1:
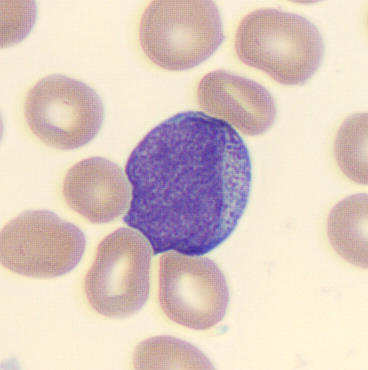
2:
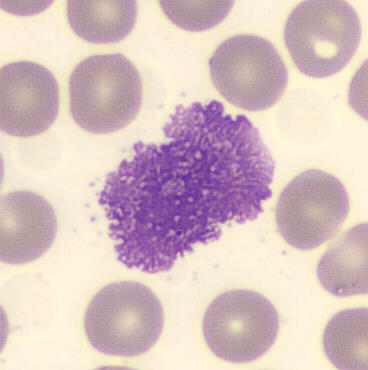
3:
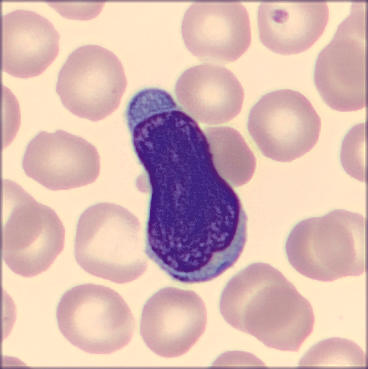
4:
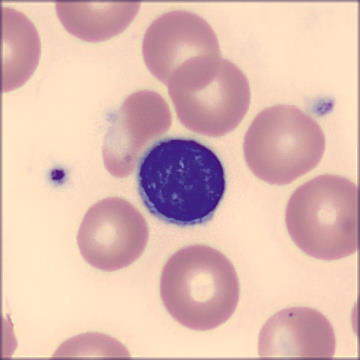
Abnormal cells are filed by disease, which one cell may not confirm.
Stained blood films; one typed cell per picture, not always from one patient.
1: myeloblast
2: lysed cell
3: Sézary cell
4: chronic lymphocytic leukemia cell